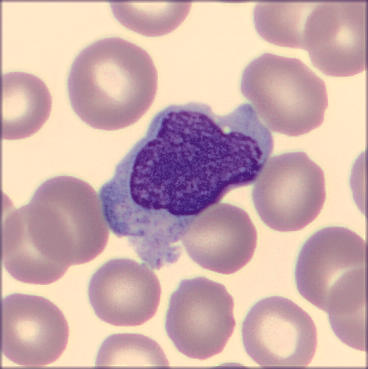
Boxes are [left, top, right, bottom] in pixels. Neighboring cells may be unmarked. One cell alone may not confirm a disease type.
Stained blood film.
[101, 101, 274, 269]: hyperbasophilic/activated lymphocyte